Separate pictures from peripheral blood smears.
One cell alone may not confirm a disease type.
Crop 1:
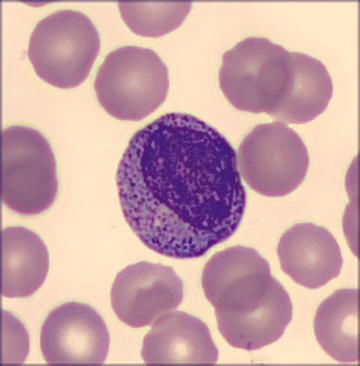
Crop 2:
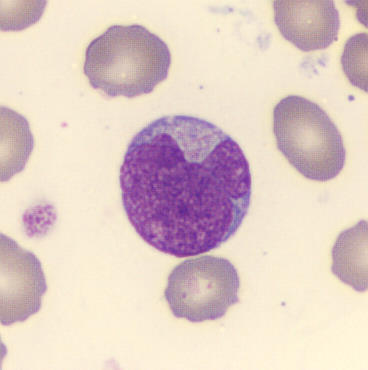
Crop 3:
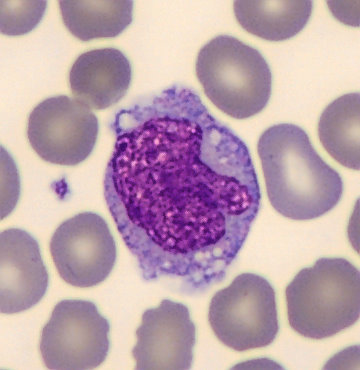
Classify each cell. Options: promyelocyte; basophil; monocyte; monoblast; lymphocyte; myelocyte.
Crop 1: myelocyte
Crop 2: monoblast
Crop 3: monocyte